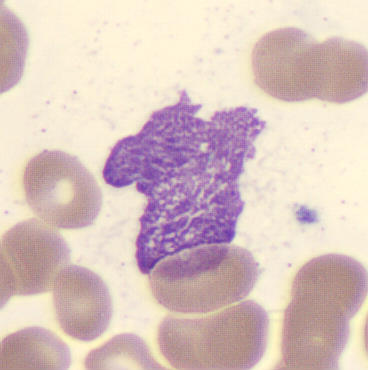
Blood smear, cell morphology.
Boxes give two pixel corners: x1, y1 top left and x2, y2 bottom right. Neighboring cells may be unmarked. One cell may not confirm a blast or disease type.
x1=99 y1=95 x2=265 y2=286: lysed cell